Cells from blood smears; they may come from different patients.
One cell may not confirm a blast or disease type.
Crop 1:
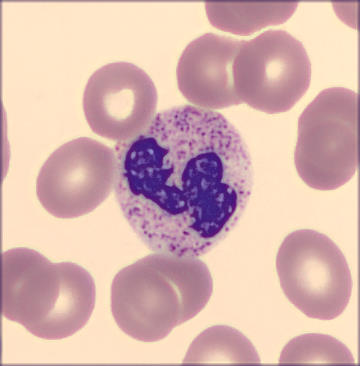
Neutrophil.
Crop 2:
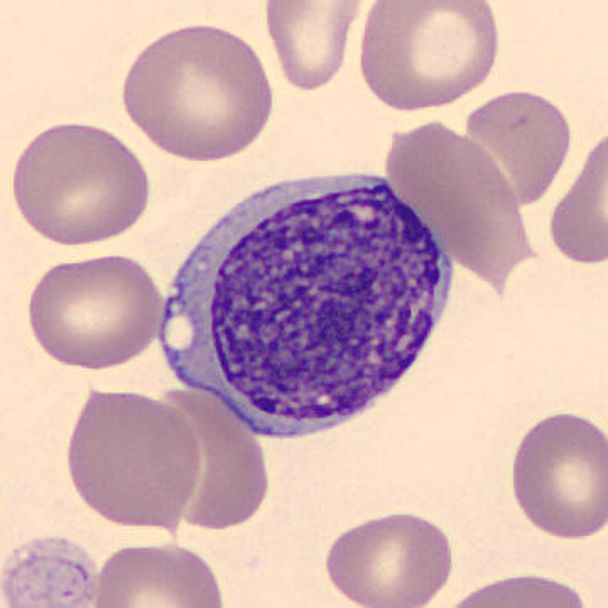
Monoblast.
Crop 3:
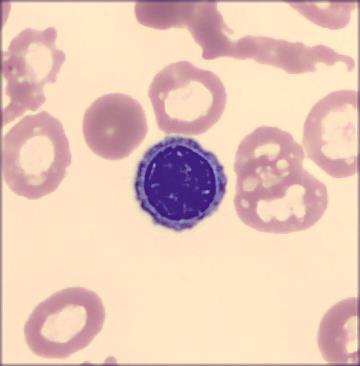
Erythroblast.